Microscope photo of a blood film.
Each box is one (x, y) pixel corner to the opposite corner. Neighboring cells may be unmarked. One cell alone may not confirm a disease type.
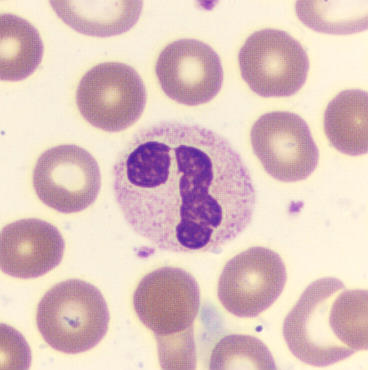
(110, 118) to (257, 257): neutrophil